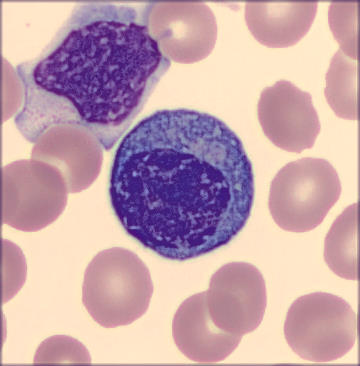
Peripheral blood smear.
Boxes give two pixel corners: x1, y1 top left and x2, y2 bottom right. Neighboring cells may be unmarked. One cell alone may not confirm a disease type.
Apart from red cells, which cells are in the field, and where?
Hyperbasophilic/activated lymphocyte: x1=26 y1=3 x2=169 y2=150
Hyperbasophilic/activated lymphocyte: x1=106 y1=106 x2=257 y2=262